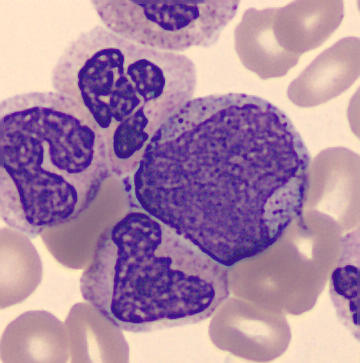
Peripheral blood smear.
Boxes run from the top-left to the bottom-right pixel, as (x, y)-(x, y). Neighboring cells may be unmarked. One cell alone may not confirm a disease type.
Promyelocyte: (108, 79)-(279, 249)